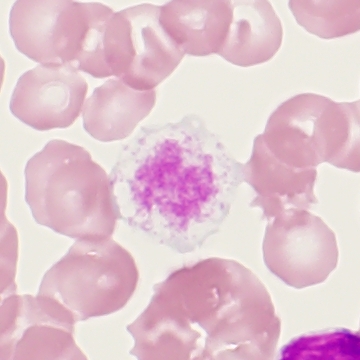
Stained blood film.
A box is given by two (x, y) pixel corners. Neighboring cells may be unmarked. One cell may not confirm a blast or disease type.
(109, 115)-(241, 256): giant platelet